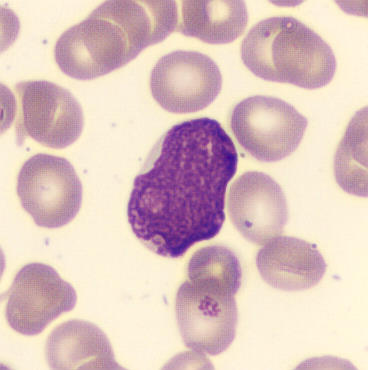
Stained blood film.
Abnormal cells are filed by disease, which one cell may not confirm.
The cell is a lymphoblast.